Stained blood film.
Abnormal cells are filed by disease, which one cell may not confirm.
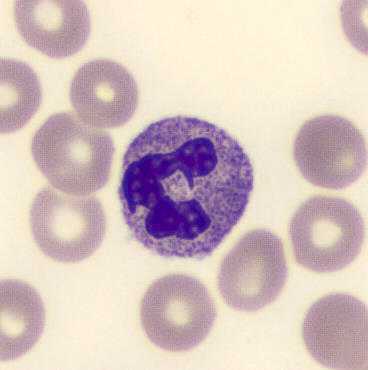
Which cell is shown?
This is a neutrophil.